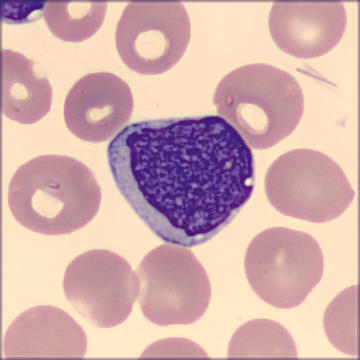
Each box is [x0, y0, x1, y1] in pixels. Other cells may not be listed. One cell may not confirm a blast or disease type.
Microscope photo of a blood film.
[0, 0, 56, 25]: undifferentiated blast
[101, 113, 250, 248]: undifferentiated blast